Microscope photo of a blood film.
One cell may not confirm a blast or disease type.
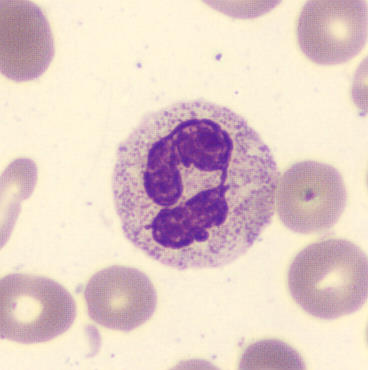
Classified as a neutrophil.